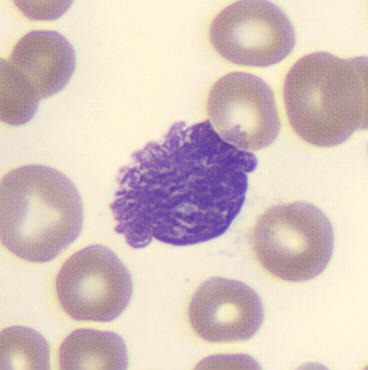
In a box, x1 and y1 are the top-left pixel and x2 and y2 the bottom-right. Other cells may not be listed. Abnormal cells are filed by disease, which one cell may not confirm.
Microscope photo of a blood film.
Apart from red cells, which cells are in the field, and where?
Lysed cell: x1=108 y1=117 x2=259 y2=250